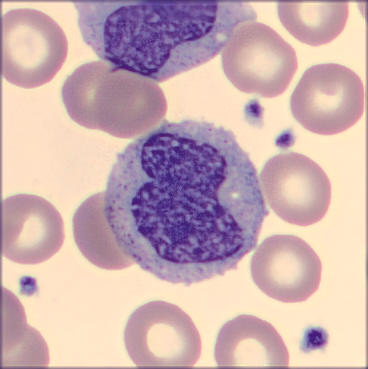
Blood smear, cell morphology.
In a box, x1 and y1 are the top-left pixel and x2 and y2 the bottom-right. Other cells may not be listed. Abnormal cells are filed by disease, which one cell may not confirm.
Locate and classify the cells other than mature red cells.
Monocyte: x1=72 y1=5 x2=239 y2=61
Lymphocyte: x1=102 y1=122 x2=265 y2=293